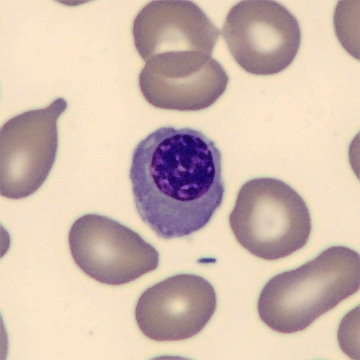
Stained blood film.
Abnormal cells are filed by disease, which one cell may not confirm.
Erythroblast.